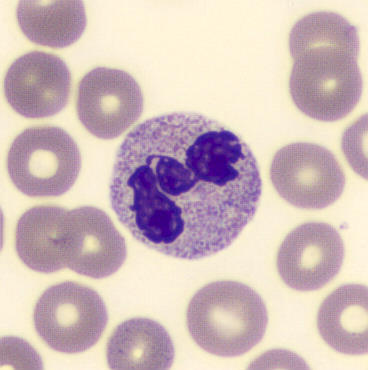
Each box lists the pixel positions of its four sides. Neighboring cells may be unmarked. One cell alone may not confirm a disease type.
Stained blood film.
left=108, top=106, right=264, bottom=260: neutrophil